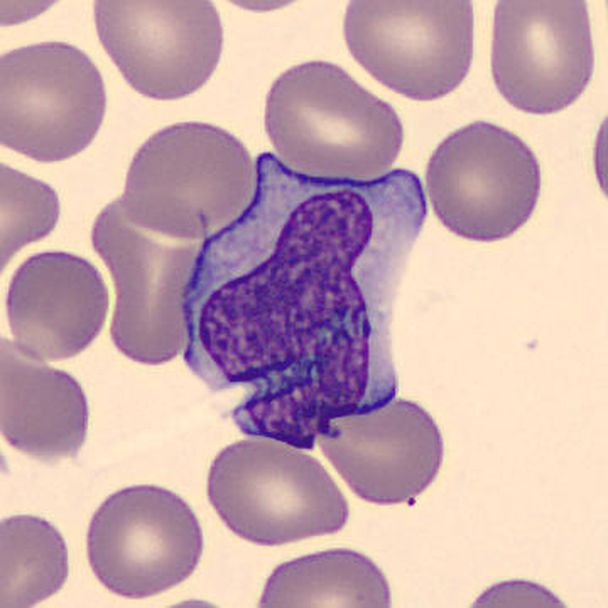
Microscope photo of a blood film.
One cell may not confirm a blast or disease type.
The cell is a hyperbasophilic/activated lymphocyte.